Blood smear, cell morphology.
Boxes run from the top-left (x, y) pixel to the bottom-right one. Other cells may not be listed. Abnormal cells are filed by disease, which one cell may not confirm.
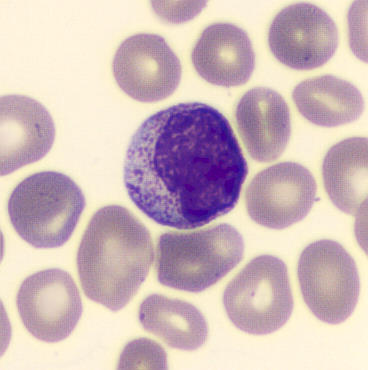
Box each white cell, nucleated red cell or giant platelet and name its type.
Myelocyte: (121, 99) to (248, 232)